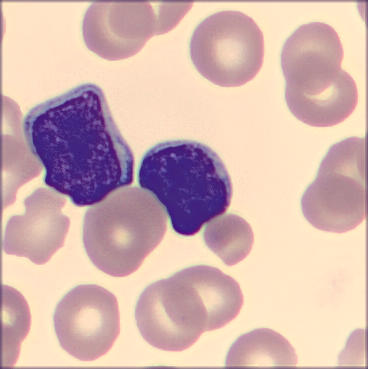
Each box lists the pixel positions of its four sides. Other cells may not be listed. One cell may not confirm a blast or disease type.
Microscope photo of a blood film.
left=23, top=81, right=133, bottom=204: chronic lymphocytic leukemia cell
left=137, top=136, right=232, bottom=235: chronic lymphocytic leukemia cell